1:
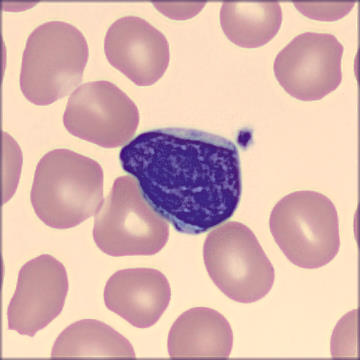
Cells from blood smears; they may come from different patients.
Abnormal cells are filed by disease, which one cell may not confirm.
Chronic lymphocytic leukemia cell.
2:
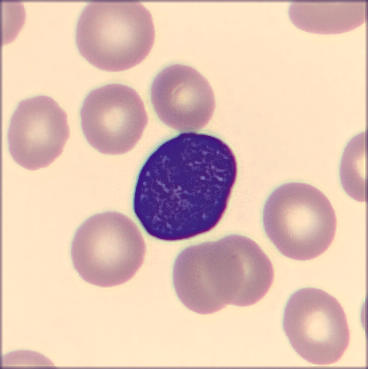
Lymphoblast.
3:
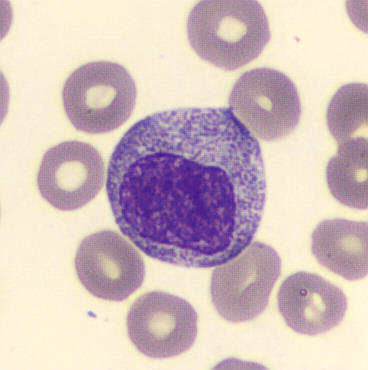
Promyelocyte.
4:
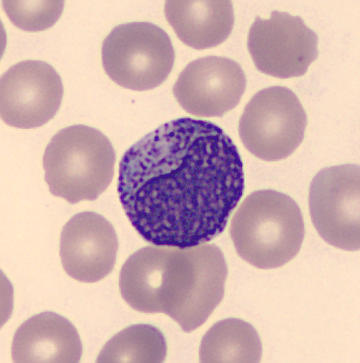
Myelocyte.
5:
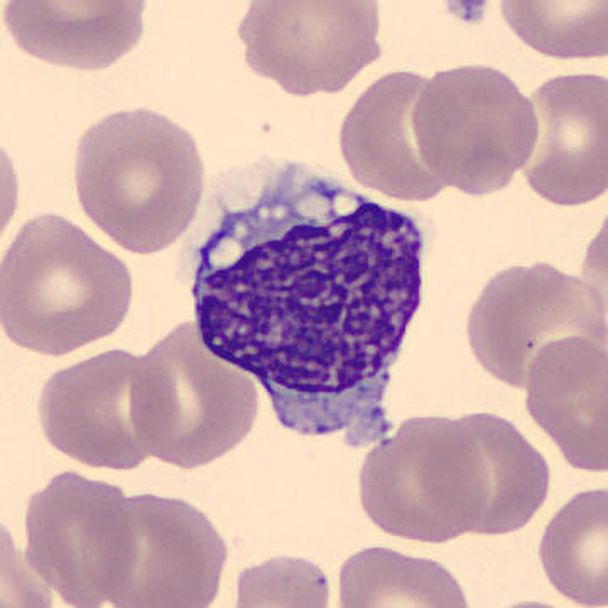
Lymphocyte.
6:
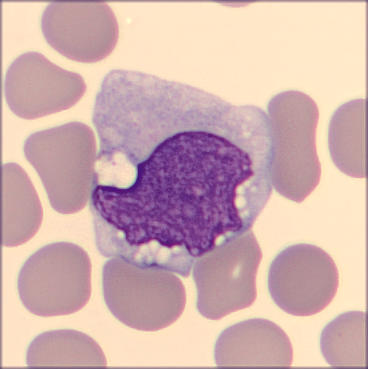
Monocyte.
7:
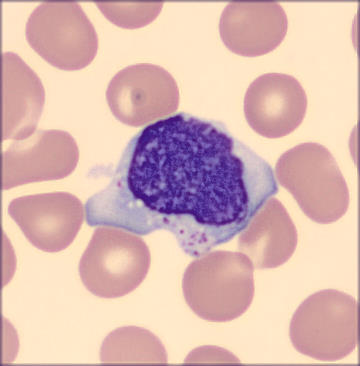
Marginal zone lymphoma cell.
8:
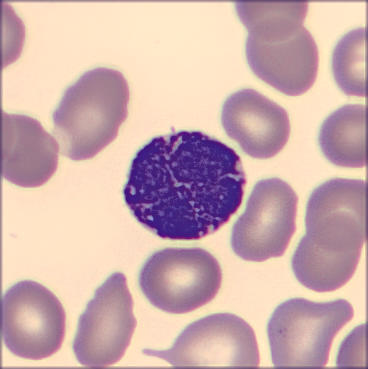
Basophil.